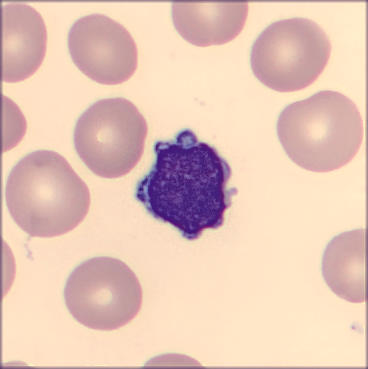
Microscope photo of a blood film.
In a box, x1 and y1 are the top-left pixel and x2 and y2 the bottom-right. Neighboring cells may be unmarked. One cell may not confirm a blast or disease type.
x1=135 y1=127 x2=231 y2=240: lymphocyte